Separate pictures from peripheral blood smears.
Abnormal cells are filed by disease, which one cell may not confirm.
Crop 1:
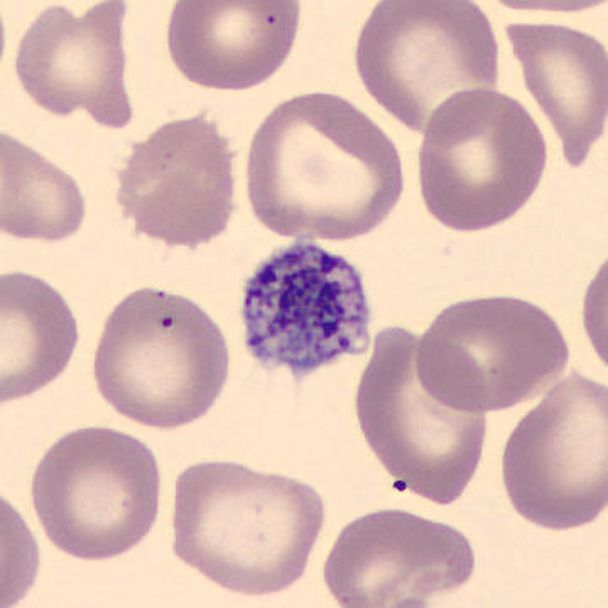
Giant platelet.
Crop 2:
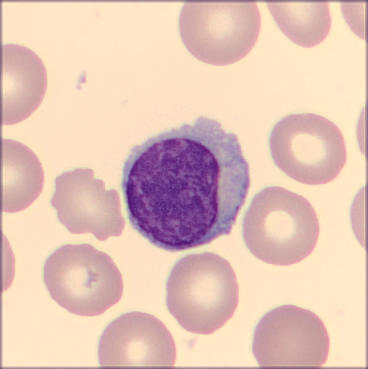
Lymphocyte.
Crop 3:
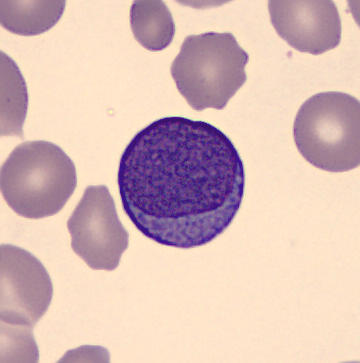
Myeloblast.
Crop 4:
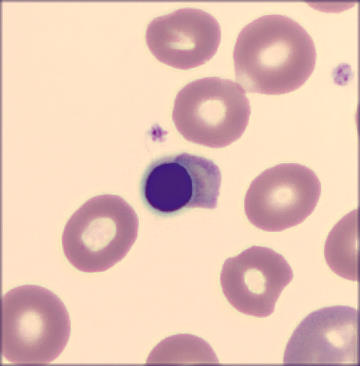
Erythroblast.
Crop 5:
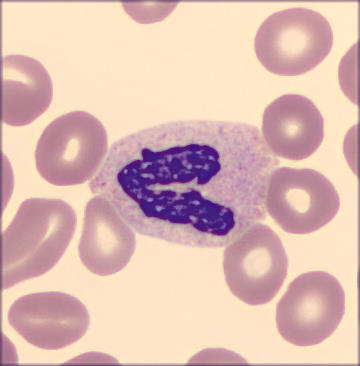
Neutrophil.
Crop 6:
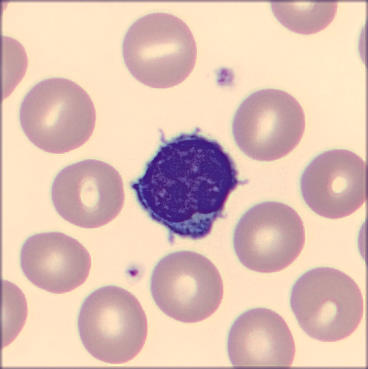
Lymphocyte.